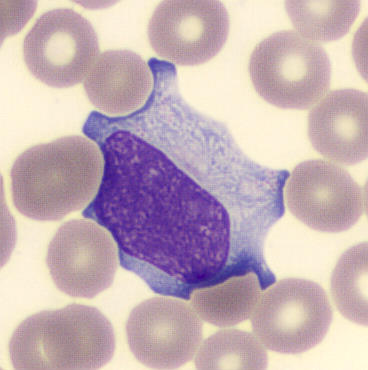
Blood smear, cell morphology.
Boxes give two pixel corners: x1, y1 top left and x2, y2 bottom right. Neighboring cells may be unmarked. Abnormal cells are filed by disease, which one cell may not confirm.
Hyperbasophilic/activated lymphocyte: x1=81 y1=61 x2=287 y2=324